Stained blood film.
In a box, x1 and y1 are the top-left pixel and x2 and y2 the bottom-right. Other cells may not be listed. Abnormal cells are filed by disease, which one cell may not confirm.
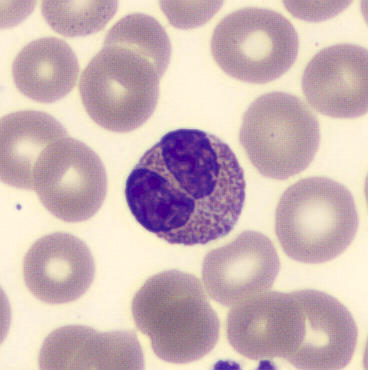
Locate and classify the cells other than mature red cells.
Eosinophil: x1=123 y1=124 x2=248 y2=249